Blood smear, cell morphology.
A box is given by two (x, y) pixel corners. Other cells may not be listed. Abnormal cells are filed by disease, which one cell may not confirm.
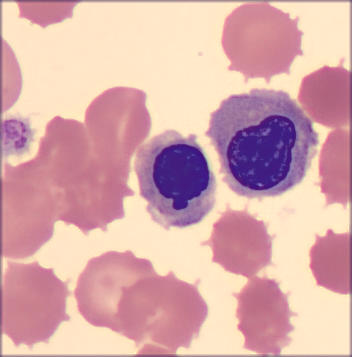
Erythroblast: (135, 129)-(216, 231)
Erythroblast: (208, 86)-(317, 200)